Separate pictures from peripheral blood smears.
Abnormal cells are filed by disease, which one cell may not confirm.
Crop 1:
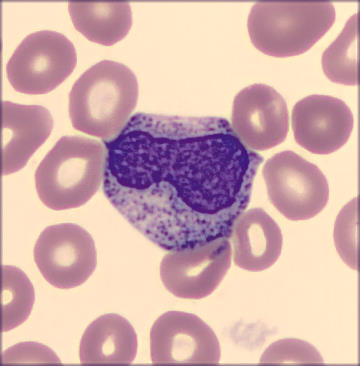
Neutrophil.
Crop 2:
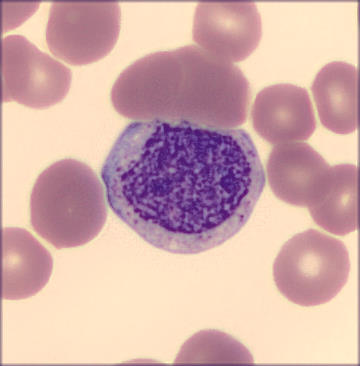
Myelocyte.
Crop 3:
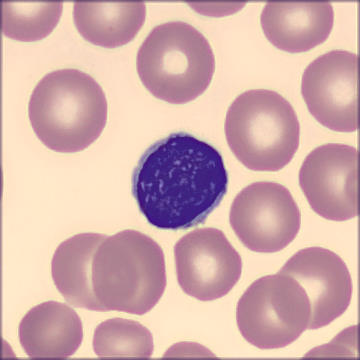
Chronic lymphocytic leukemia cell.
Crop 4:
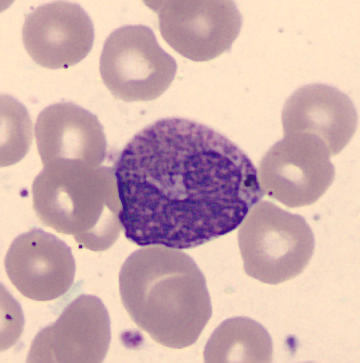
Metamyelocyte.